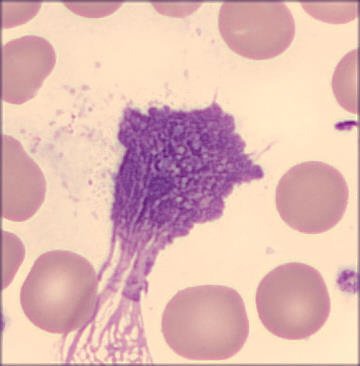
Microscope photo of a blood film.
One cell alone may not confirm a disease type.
Classified as a lysed cell.